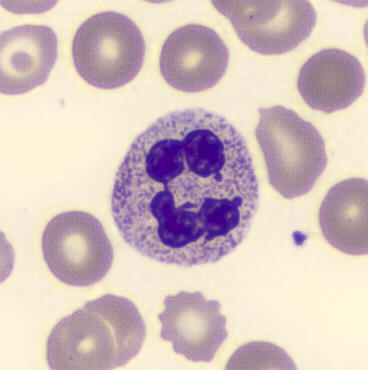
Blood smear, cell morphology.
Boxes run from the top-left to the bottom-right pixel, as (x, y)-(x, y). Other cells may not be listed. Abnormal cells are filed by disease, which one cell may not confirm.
(108, 105)-(261, 270): neutrophil